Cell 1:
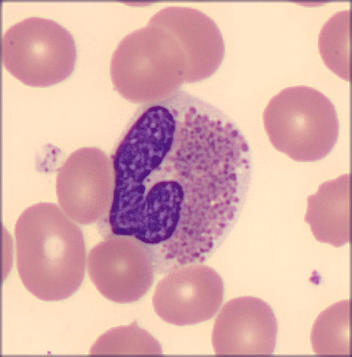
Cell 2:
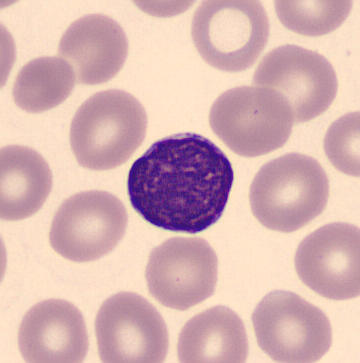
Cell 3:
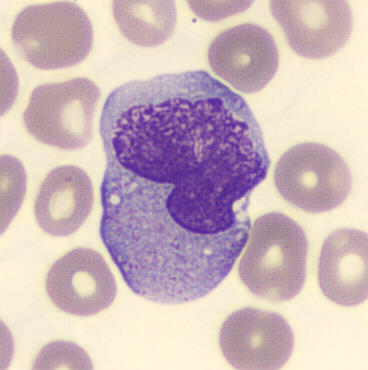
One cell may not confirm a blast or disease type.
Cells from blood smears; they may come from different patients.
Cell 1: eosinophil
Cell 2: chronic lymphocytic leukemia cell
Cell 3: monocyte